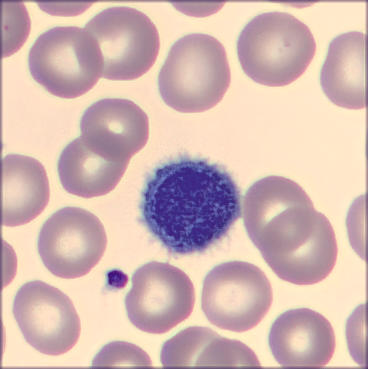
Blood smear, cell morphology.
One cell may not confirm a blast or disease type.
Giant platelet.